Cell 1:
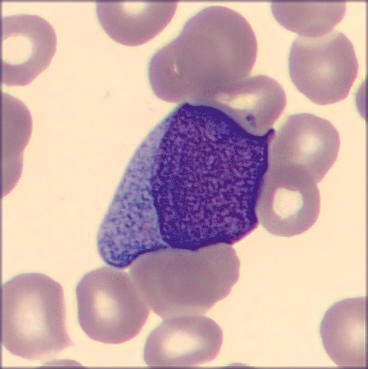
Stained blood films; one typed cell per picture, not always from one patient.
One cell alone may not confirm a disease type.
Myeloblast.
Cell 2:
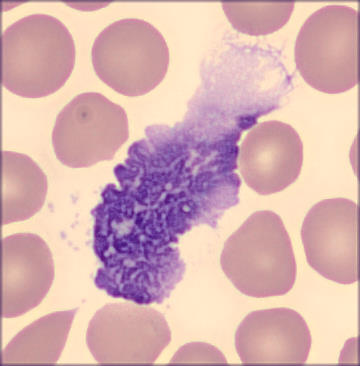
Lysed cell.
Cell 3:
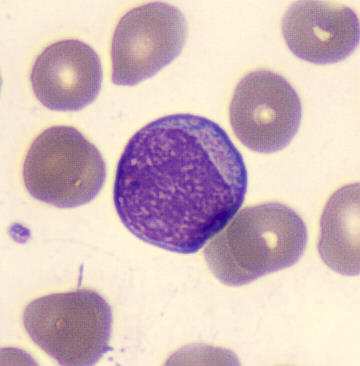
Mantle cell lymphoma cell.